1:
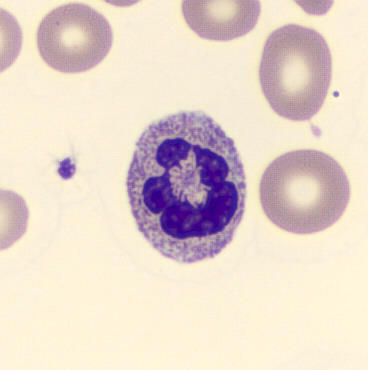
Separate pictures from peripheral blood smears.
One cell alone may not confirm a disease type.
Neutrophil.
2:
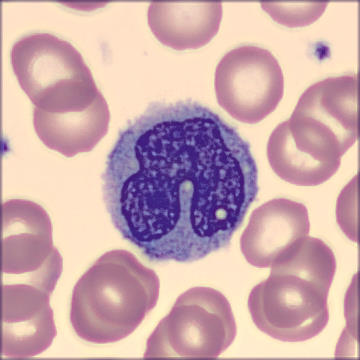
Monocyte.
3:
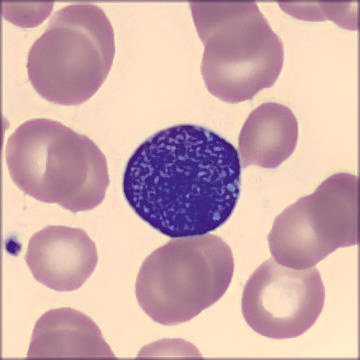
Undifferentiated blast.
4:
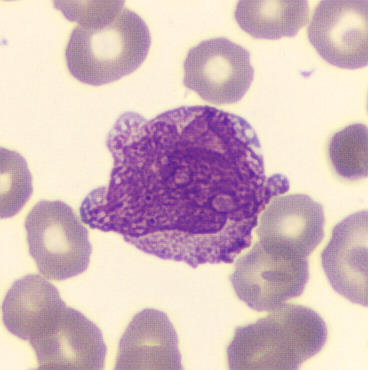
Acute promyelocytic leukemia (AML-M3) cell.
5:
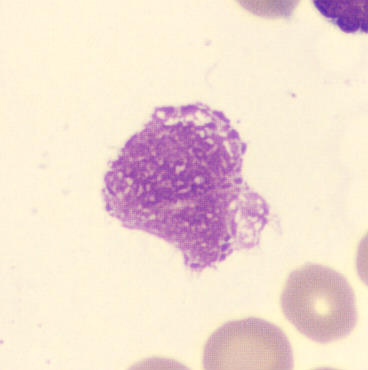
Lysed cell.
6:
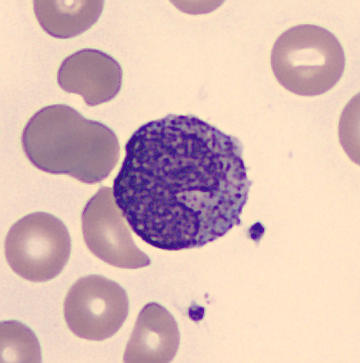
Metamyelocyte.